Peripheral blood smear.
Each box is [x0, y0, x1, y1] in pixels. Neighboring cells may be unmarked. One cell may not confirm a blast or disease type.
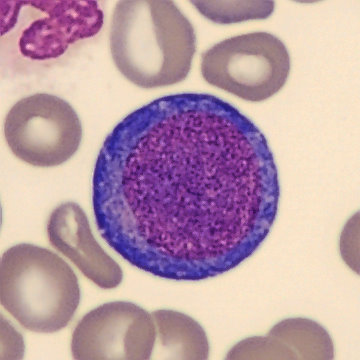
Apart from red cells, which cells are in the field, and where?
Neutrophil: [1, 0, 108, 83]
Undifferentiated blast: [88, 89, 282, 284]